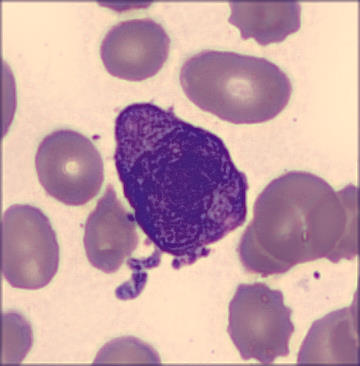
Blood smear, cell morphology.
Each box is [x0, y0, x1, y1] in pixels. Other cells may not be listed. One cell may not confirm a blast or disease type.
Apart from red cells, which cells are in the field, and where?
Acute promyelocytic leukemia (AML-M3) cell: [111, 99, 247, 262]